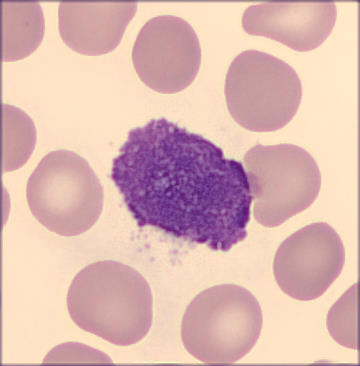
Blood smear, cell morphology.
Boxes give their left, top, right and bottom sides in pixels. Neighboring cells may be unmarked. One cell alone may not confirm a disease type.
left=109, top=117, right=252, bottom=254: lysed cell